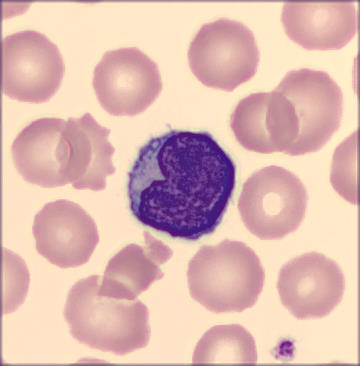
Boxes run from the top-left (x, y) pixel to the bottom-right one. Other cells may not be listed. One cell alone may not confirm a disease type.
Peripheral blood smear.
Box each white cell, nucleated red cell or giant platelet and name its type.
Lymphocyte: (125, 126) to (236, 241)